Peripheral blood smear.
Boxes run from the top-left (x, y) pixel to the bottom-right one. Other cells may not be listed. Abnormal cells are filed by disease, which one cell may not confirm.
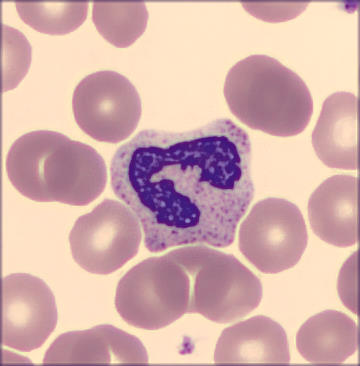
Neutrophil: (110, 116) to (255, 255)